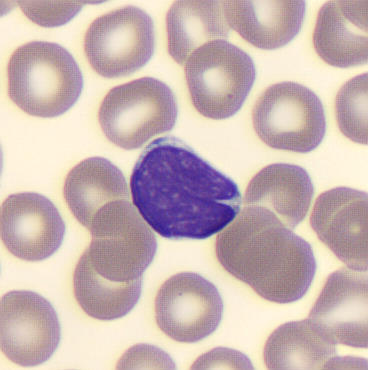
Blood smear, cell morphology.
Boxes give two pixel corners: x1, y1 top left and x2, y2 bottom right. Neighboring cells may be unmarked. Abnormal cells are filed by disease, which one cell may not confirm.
x1=128 y1=133 x2=242 y2=241: follicular lymphoma cell